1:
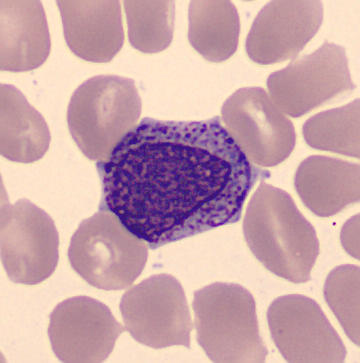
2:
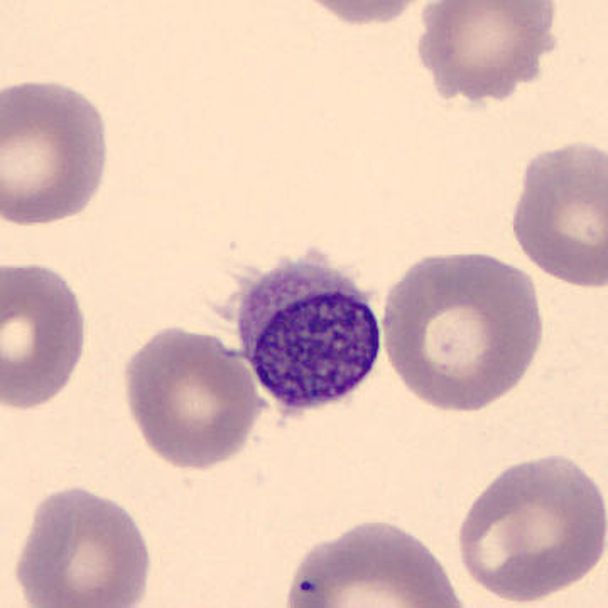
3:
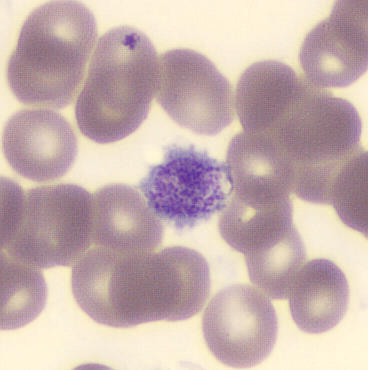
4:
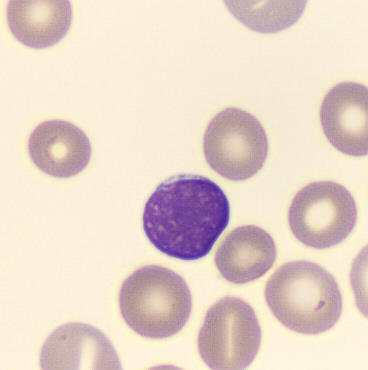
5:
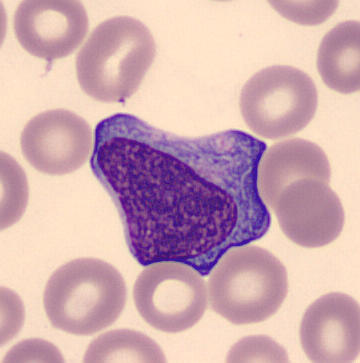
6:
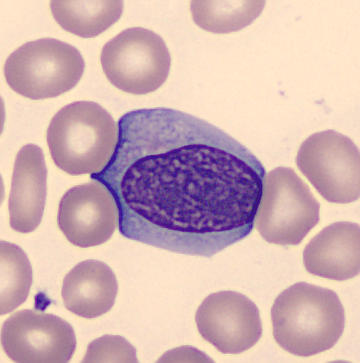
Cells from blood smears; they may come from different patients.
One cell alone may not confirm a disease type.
1: myelocyte
2: giant platelet
3: giant platelet
4: follicular lymphoma cell
5: hyperbasophilic/activated lymphocyte
6: hyperbasophilic/activated lymphocyte